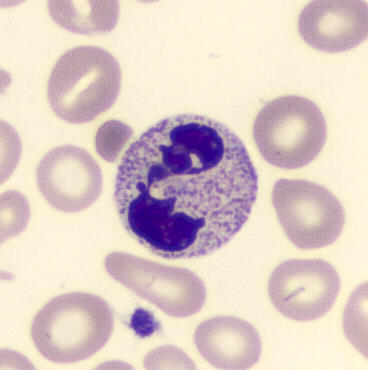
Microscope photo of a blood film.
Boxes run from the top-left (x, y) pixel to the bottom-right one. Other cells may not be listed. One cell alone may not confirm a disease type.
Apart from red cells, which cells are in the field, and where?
Neutrophil: (112, 109) to (260, 261)